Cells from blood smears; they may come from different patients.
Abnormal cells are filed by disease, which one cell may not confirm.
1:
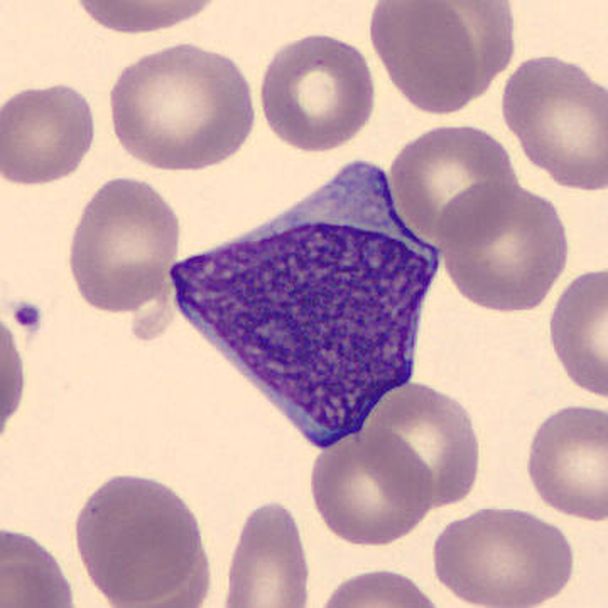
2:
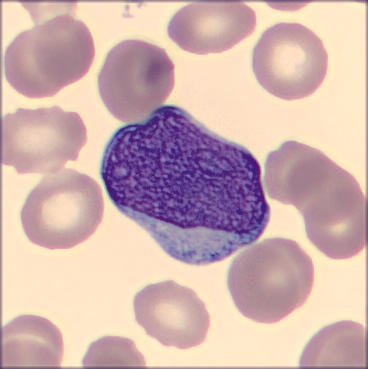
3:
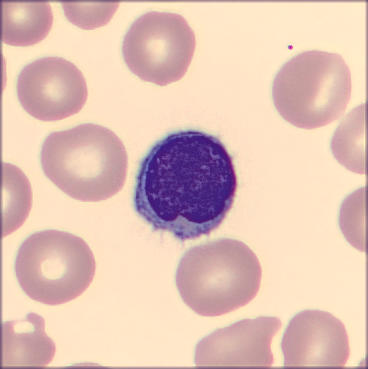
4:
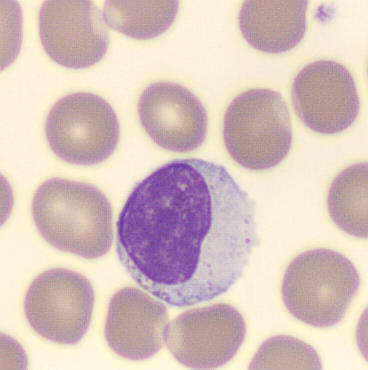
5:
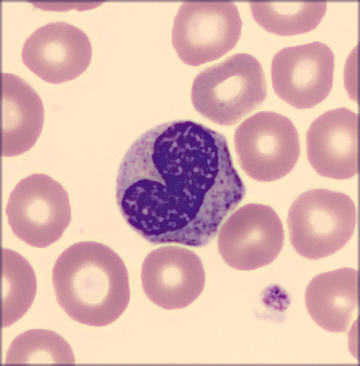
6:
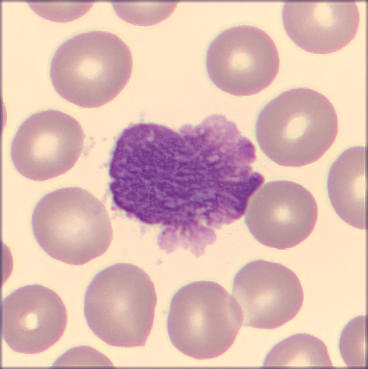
1: myeloblast
2: myeloblast
3: lymphocyte
4: large granular lymphocyte
5: metamyelocyte
6: lysed cell